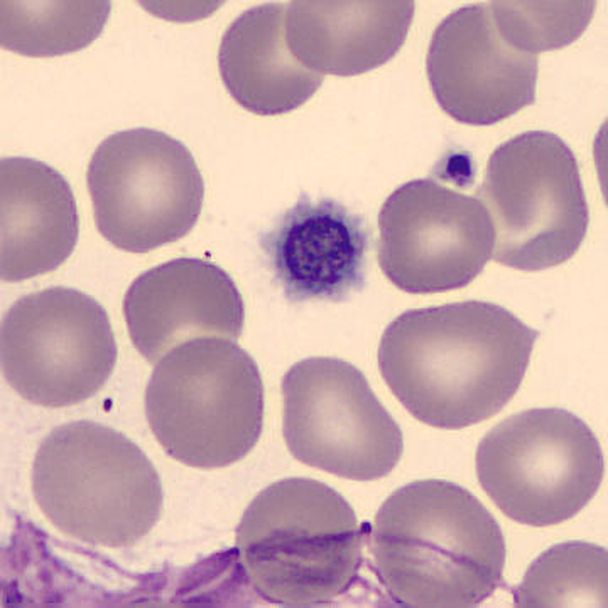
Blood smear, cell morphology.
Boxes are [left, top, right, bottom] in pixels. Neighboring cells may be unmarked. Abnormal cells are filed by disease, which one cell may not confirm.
[265, 197, 370, 303]: giant platelet